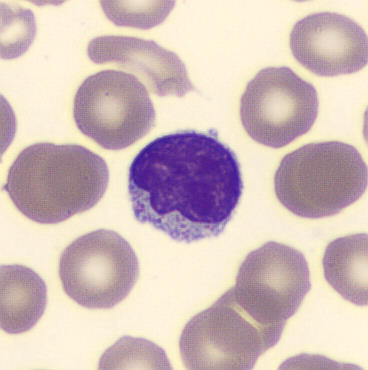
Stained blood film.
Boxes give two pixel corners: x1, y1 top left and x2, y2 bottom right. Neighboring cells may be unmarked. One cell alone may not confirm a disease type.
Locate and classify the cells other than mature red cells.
Lymphocyte: x1=126 y1=127 x2=244 y2=244